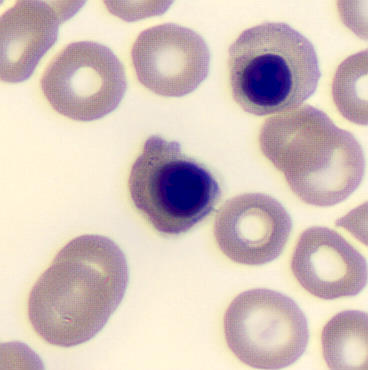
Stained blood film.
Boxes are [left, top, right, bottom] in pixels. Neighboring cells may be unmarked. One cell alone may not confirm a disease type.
Erythroblast: [127, 135, 220, 238]
Erythroblast: [225, 19, 321, 117]